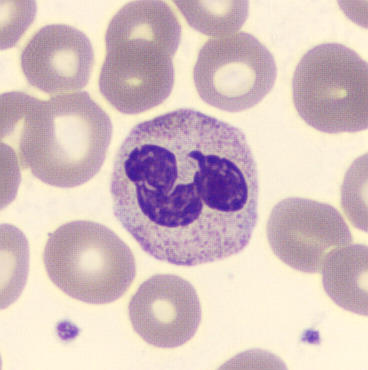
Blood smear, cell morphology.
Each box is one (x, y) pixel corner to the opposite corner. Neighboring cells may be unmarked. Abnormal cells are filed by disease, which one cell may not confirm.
Neutrophil: (109, 107) to (262, 268)